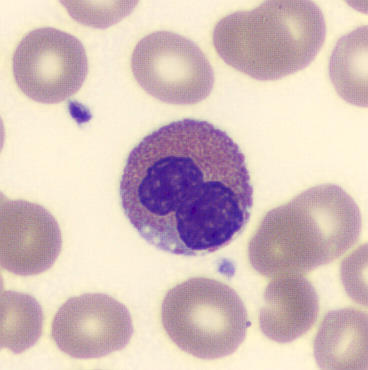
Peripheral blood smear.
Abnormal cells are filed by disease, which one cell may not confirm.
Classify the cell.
Eosinophil.